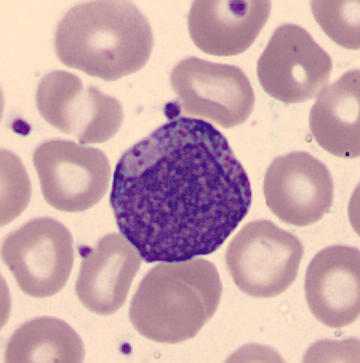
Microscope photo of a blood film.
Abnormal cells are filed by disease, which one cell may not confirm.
Promyelocyte.